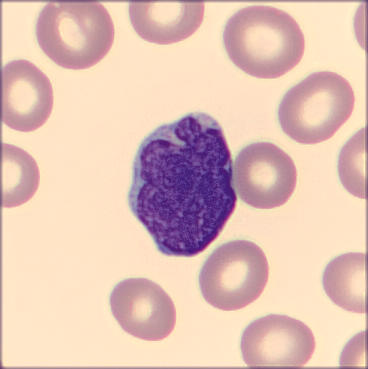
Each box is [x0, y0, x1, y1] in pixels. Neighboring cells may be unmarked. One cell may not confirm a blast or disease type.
Stained blood film.
Lymphoblast: [127, 108, 237, 257]